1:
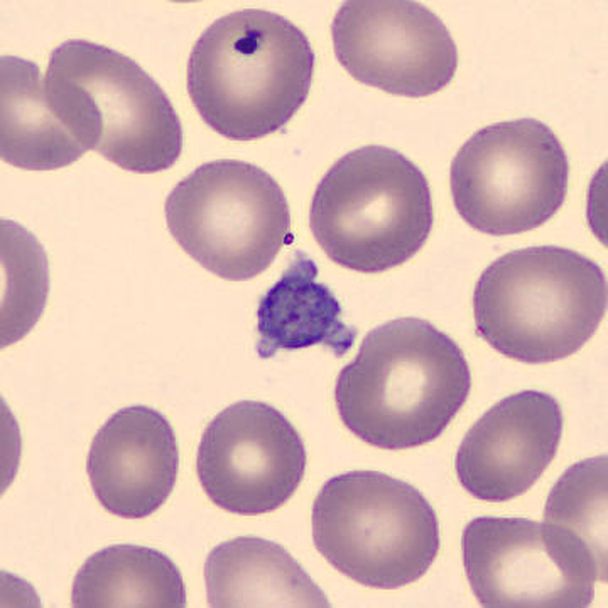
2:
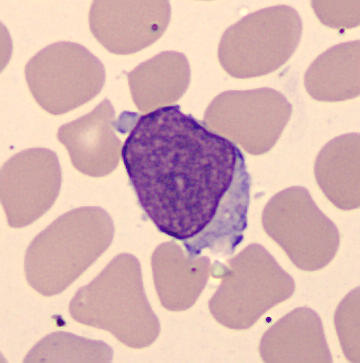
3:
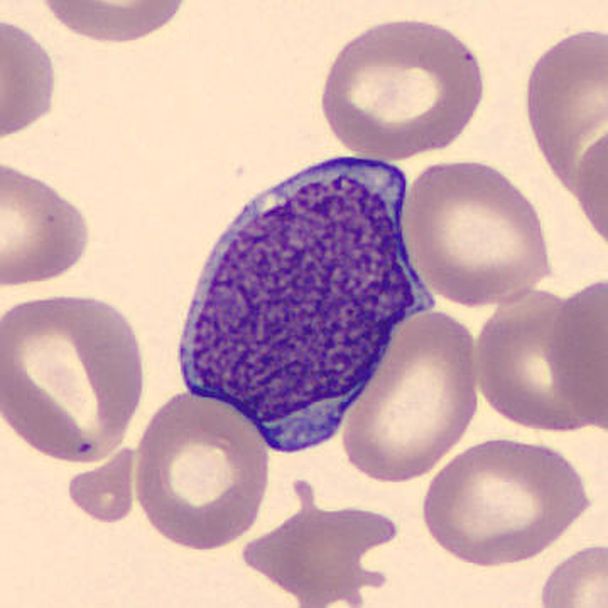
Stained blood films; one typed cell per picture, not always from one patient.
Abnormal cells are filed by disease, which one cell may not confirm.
1: giant platelet
2: mantle cell lymphoma cell
3: myeloblast